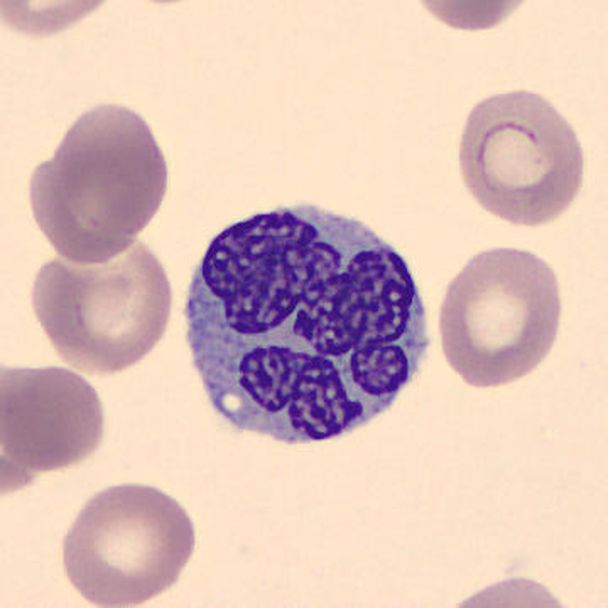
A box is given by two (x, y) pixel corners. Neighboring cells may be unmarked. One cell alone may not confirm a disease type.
Microscope photo of a blood film.
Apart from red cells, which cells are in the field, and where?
Monocyte: (180, 199)-(431, 447)